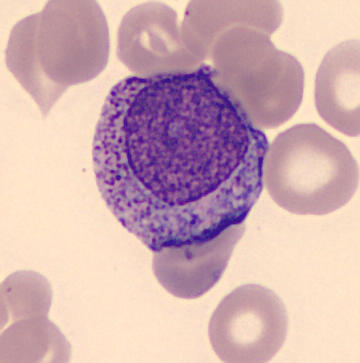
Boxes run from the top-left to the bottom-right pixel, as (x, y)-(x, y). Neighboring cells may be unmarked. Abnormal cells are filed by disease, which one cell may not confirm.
Stained blood film.
Promyelocyte: (90, 59)-(265, 296)